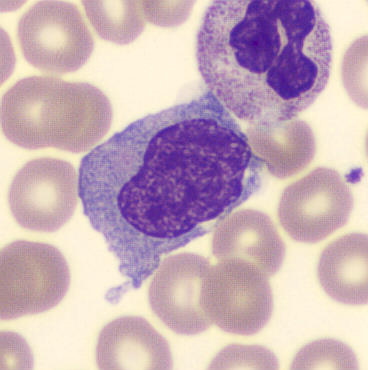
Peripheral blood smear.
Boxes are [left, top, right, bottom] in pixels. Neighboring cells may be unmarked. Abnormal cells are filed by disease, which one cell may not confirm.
Hyperbasophilic/activated lymphocyte: [79, 90, 261, 285]
Neutrophil: [192, 0, 337, 112]